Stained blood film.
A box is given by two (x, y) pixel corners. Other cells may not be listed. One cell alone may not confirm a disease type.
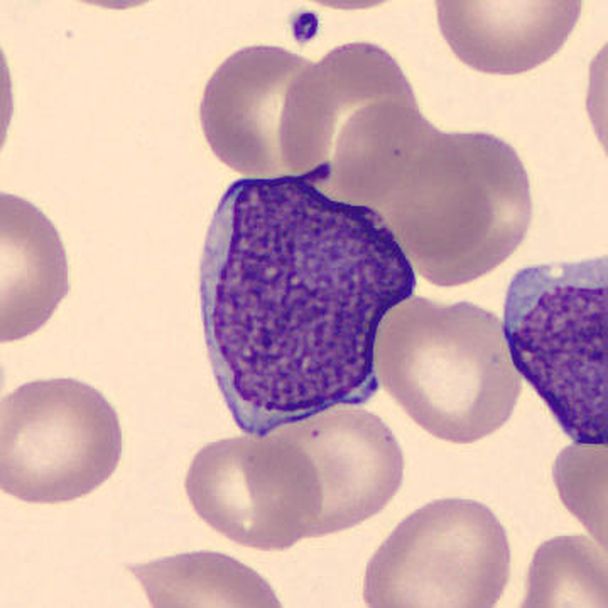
Myeloblast: (195, 169)-(417, 435)